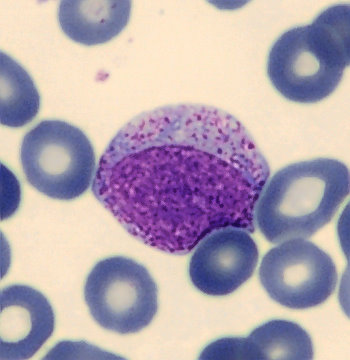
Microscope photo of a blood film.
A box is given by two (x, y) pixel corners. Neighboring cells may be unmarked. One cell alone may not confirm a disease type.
Promyelocyte: (90, 102)-(270, 256)